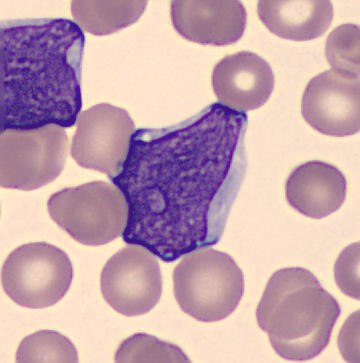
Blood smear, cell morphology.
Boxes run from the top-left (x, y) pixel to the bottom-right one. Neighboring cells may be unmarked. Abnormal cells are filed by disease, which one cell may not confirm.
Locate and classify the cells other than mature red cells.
Lymphoblast: (0, 22) to (102, 131)
Lymphoblast: (111, 102) to (251, 263)